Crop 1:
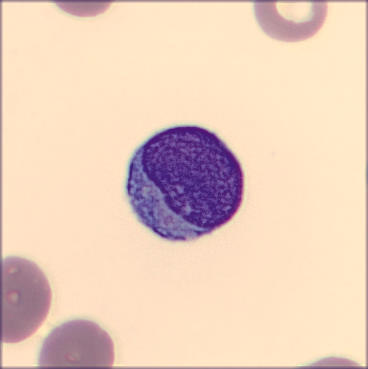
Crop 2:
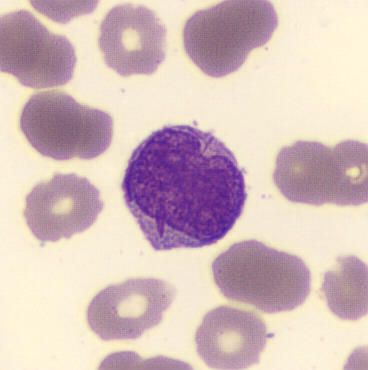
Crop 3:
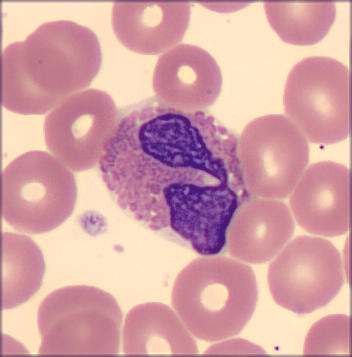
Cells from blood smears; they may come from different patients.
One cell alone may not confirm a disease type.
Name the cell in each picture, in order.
Crop 1: lymphocyte
Crop 2: acute promyelocytic leukemia (AML-M3) cell
Crop 3: eosinophil